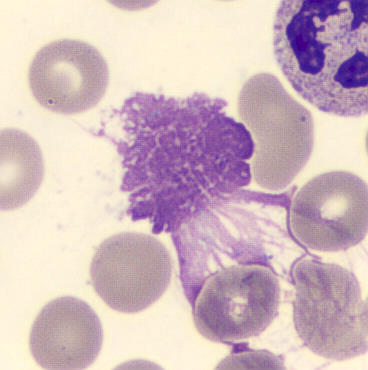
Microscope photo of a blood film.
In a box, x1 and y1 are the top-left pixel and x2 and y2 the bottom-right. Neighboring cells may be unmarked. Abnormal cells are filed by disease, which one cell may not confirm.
x1=105 y1=88 x2=257 y2=234: lysed cell